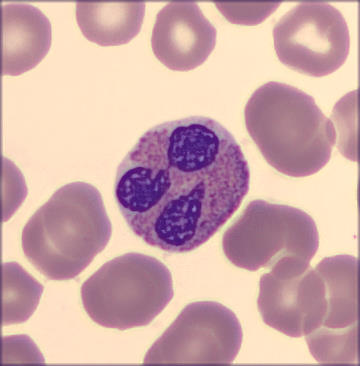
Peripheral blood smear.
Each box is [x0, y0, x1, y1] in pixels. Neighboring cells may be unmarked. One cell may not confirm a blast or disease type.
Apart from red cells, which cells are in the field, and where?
Eosinophil: [112, 115, 250, 256]